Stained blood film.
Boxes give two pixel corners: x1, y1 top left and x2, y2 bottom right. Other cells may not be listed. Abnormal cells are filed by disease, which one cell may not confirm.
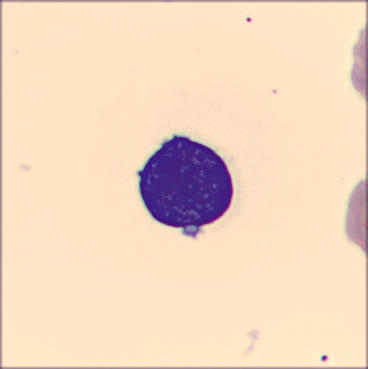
x1=135 y1=132 x2=234 y2=237: lymphoblast